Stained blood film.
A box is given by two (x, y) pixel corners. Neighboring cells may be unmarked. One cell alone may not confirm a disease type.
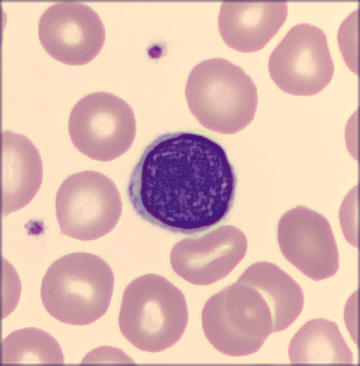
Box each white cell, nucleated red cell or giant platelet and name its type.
Lymphocyte: (126, 129)-(238, 234)